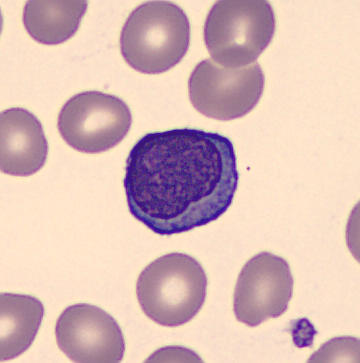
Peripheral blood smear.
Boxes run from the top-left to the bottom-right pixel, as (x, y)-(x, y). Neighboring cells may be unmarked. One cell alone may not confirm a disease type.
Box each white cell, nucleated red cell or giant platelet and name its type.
Lymphocyte: (123, 126)-(240, 235)